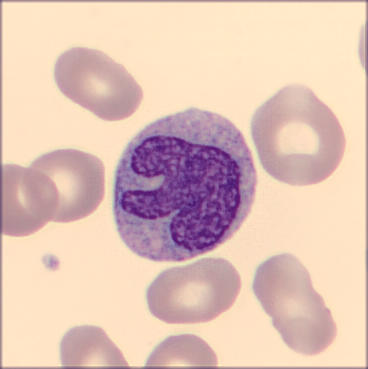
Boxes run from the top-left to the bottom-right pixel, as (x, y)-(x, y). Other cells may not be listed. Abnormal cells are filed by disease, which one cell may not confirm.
Peripheral blood smear.
Monocyte: (110, 107)-(258, 264)